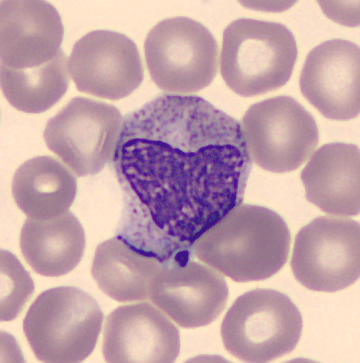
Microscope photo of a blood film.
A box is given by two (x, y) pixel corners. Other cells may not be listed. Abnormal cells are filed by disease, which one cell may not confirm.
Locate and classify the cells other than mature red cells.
Metamyelocyte: (112, 95)-(251, 260)